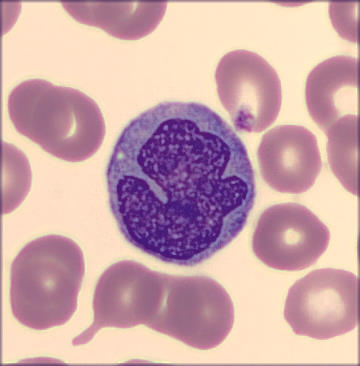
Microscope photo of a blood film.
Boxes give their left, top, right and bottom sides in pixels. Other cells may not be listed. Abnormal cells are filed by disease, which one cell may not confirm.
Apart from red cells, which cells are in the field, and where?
Monocyte: left=102, top=99, right=256, bottom=267